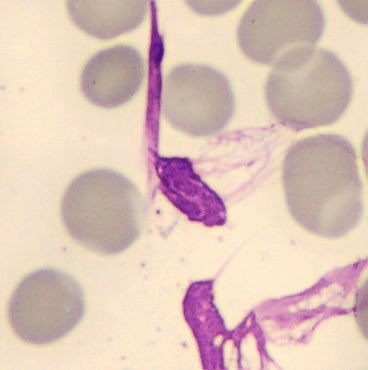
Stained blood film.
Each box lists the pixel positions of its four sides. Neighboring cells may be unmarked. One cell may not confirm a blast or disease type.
Lysed cell: left=137, top=6, right=244, bottom=370